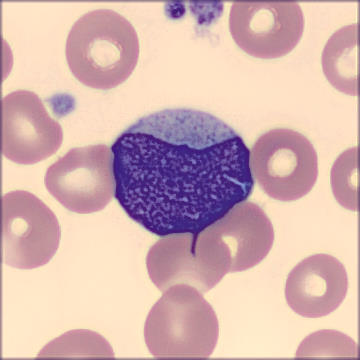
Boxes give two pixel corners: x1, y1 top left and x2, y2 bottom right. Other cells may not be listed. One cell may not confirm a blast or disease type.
Blood smear, cell morphology.
Myeloblast: x1=111 y1=104 x2=255 y2=237